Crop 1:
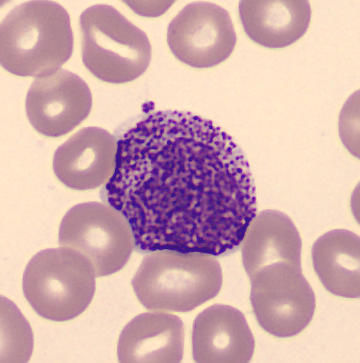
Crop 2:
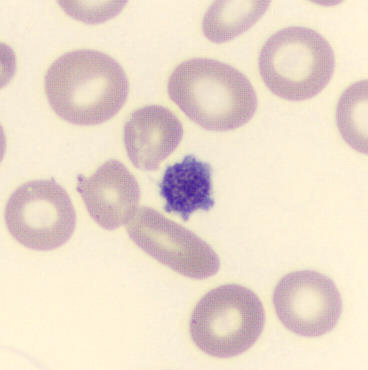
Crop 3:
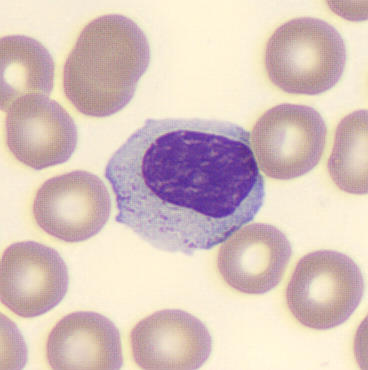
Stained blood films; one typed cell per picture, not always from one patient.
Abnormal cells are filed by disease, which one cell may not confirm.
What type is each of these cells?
Crop 1: myelocyte
Crop 2: giant platelet
Crop 3: large granular lymphocyte